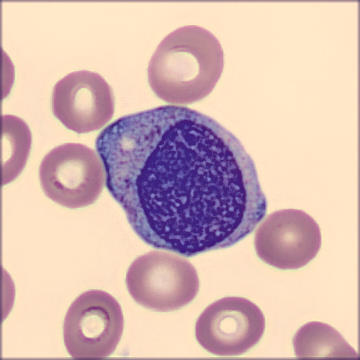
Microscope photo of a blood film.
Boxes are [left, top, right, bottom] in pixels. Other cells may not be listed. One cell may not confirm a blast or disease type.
[93, 104, 268, 257]: acute promyelocytic leukemia (AML-M3) cell